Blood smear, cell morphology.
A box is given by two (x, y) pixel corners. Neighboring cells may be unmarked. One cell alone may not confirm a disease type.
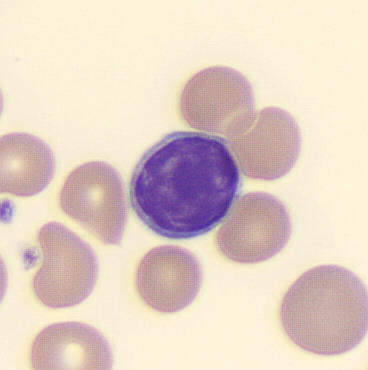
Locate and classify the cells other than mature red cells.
Chronic lymphocytic leukemia cell: (127, 129)-(241, 241)